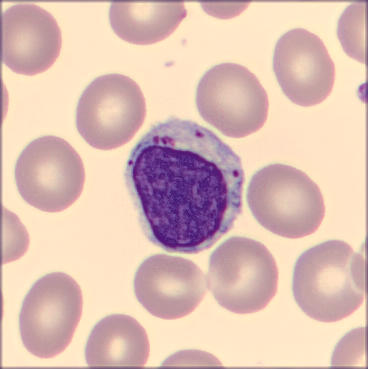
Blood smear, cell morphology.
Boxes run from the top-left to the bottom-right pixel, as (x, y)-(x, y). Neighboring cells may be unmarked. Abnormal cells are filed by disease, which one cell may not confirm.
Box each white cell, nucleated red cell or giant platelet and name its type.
Large granular lymphocyte: (125, 118)-(245, 253)